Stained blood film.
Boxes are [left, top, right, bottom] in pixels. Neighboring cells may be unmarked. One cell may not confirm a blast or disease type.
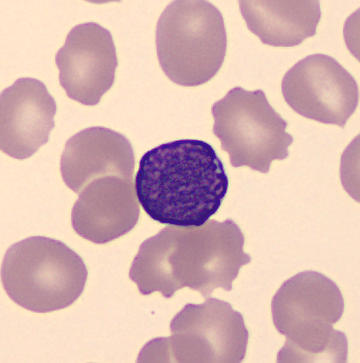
Follicular lymphoma cell: [133, 135, 230, 226]